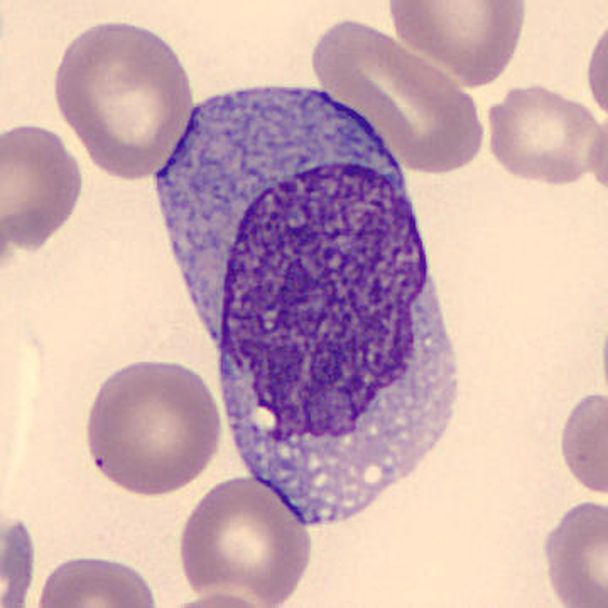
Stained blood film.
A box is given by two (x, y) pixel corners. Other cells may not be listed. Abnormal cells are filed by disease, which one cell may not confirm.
Monoblast: (162, 80)-(457, 533)